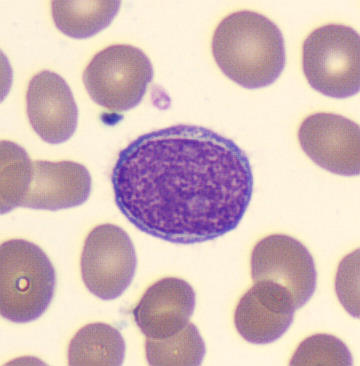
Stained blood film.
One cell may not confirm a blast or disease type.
Mantle cell lymphoma cell.